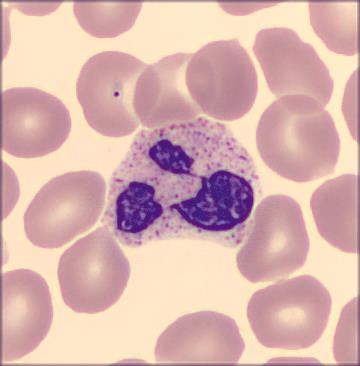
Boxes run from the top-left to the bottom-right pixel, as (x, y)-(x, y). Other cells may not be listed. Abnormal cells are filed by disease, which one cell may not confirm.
Microscope photo of a blood film.
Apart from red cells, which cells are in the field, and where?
Neutrophil: (106, 116)-(260, 252)